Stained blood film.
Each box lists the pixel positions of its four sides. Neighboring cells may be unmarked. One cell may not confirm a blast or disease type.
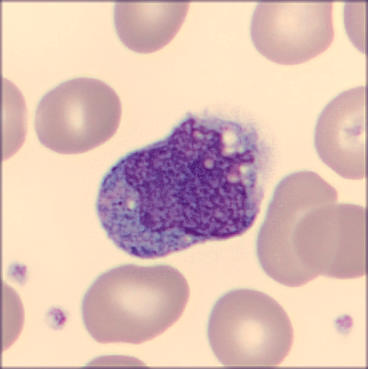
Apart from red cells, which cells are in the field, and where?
Monocyte: left=94, top=112, right=269, bottom=261